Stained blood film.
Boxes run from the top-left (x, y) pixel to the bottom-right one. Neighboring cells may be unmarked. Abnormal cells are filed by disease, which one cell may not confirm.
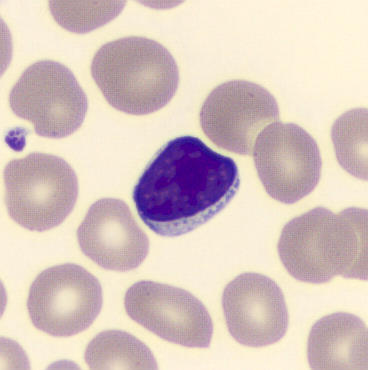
Chronic lymphocytic leukemia cell: (131, 133) to (241, 239)